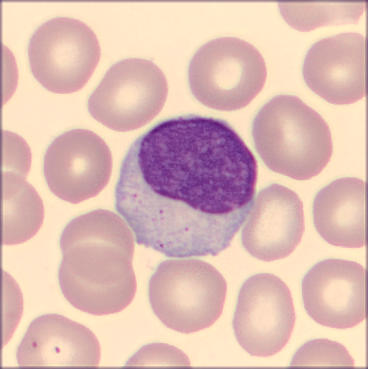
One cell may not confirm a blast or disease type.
Microscope photo of a blood film.
Classified as a large granular lymphocyte.